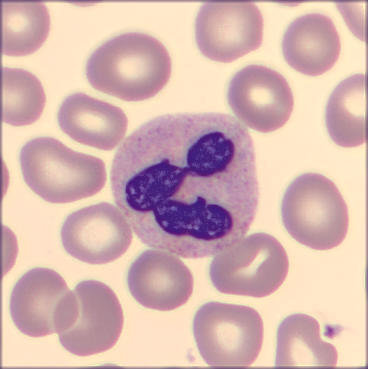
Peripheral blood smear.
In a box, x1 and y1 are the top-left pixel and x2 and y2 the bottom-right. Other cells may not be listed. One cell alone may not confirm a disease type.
Neutrophil: x1=110 y1=107 x2=261 y2=258